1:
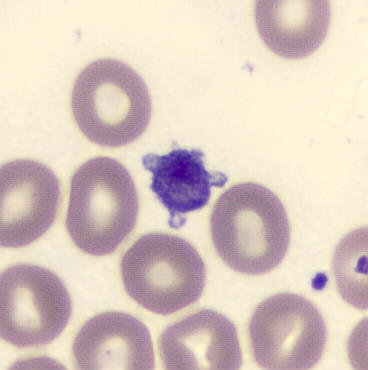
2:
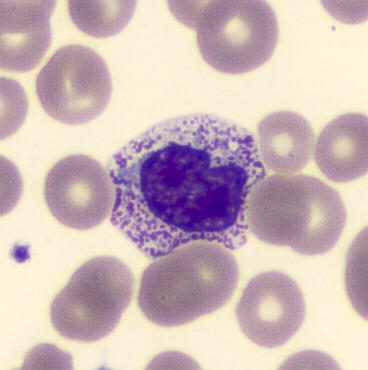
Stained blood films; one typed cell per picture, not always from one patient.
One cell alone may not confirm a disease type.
1: giant platelet
2: metamyelocyte